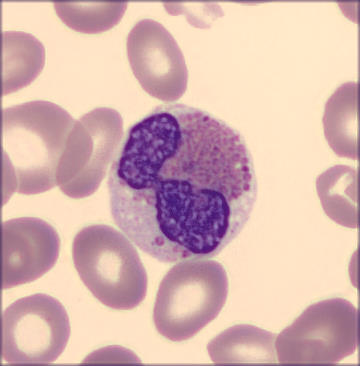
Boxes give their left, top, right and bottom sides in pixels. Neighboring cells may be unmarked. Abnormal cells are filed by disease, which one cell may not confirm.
Stained blood film.
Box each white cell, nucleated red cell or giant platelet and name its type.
Eosinophil: left=106, top=103, right=257, bottom=263